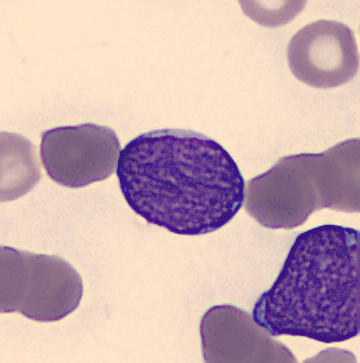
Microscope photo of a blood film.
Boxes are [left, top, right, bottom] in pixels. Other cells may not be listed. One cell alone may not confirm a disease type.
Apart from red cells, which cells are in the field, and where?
Lymphoblast: [117, 124, 244, 238]
Lymphoblast: [260, 233, 355, 342]